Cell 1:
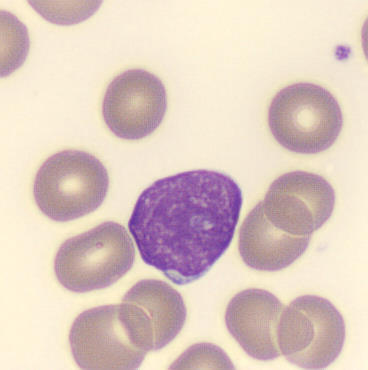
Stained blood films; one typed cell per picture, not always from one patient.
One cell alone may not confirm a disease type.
Undifferentiated blast.
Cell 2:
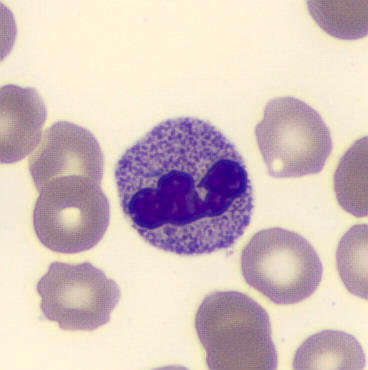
Neutrophil.